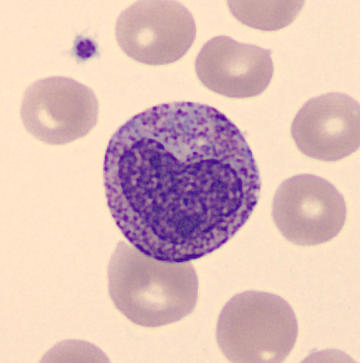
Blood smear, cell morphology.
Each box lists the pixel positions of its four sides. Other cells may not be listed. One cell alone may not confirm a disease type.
Metamyelocyte: left=100, top=99, right=262, bottom=264